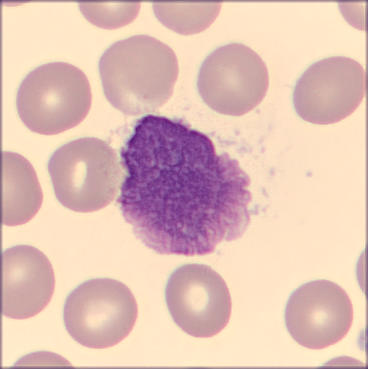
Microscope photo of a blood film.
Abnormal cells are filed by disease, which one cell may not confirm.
This is a lysed cell.